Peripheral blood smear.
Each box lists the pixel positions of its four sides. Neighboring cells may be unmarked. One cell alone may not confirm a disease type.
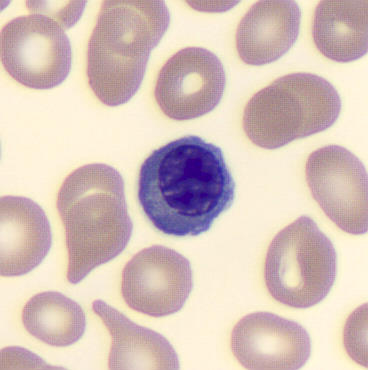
Erythroblast: left=134, top=132, right=239, bottom=240